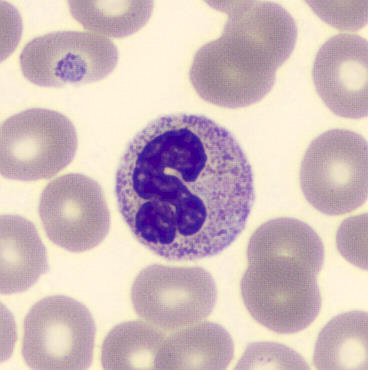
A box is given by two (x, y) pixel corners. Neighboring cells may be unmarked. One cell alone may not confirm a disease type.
Blood smear, cell morphology.
Neutrophil: (113, 111)-(258, 264)